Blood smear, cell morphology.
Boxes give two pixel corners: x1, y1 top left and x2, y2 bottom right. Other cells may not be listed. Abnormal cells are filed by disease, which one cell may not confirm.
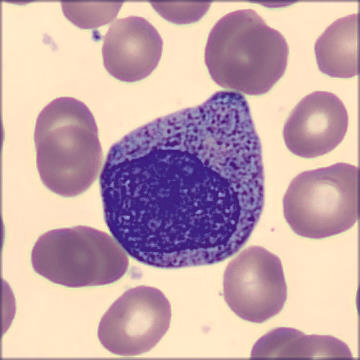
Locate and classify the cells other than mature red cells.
Acute promyelocytic leukemia (AML-M3) cell: x1=97 y1=91 x2=268 y2=271